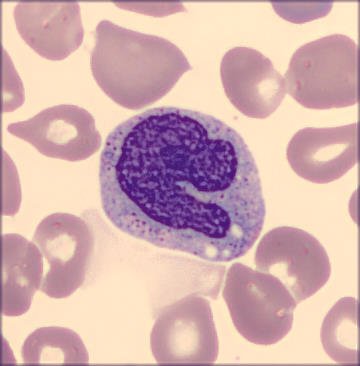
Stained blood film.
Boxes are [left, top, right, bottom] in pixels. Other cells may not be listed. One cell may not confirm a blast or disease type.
[95, 105, 267, 263]: monocyte